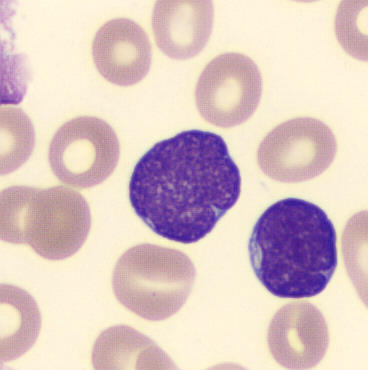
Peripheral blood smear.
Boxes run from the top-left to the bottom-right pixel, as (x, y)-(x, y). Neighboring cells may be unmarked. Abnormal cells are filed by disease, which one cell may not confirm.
Mantle cell lymphoma cell: (126, 126)-(243, 244)
Mantle cell lymphoma cell: (244, 194)-(339, 298)